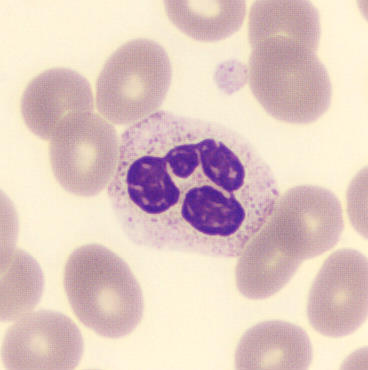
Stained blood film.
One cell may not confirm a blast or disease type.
Neutrophil.